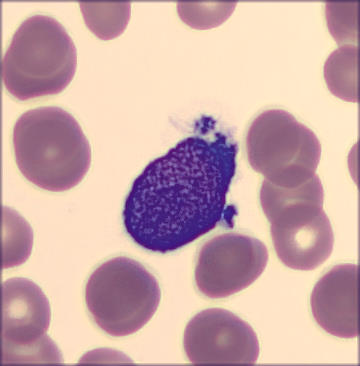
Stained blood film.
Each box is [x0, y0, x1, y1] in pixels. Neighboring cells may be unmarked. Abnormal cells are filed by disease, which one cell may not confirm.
[122, 115, 238, 256]: undifferentiated blast